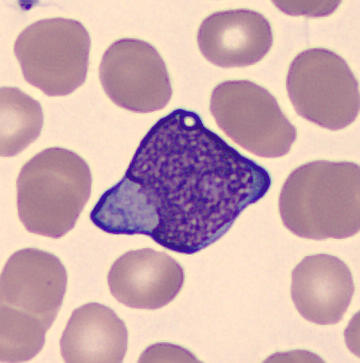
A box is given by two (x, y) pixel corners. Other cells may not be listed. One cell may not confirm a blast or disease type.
Microscope photo of a blood film.
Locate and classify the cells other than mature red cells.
Myeloblast: (89, 105)-(266, 255)